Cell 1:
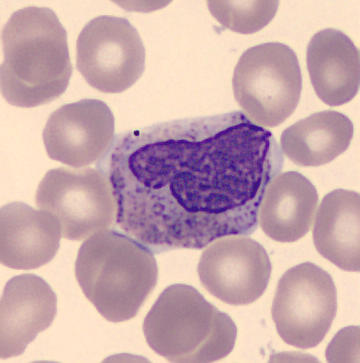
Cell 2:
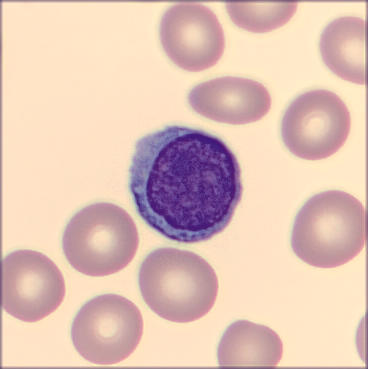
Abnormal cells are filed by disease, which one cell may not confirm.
Stained blood films; one typed cell per picture, not always from one patient.
Cell 1: metamyelocyte
Cell 2: lymphocyte